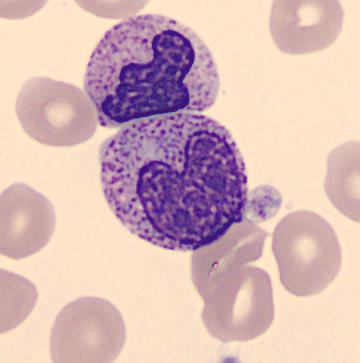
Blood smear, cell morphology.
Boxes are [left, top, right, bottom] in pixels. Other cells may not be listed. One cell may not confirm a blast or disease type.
[96, 110, 250, 254]: metamyelocyte